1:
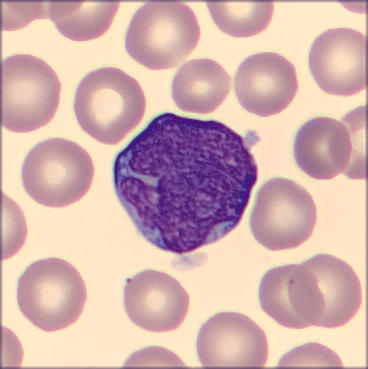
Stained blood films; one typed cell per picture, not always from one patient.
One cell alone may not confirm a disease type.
Lymphoblast.
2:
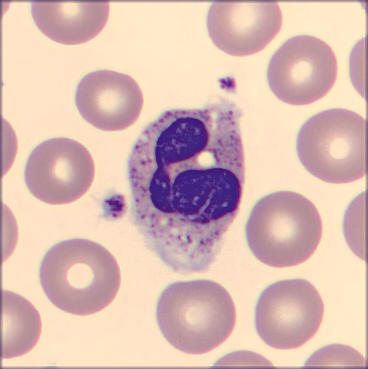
Neutrophil.
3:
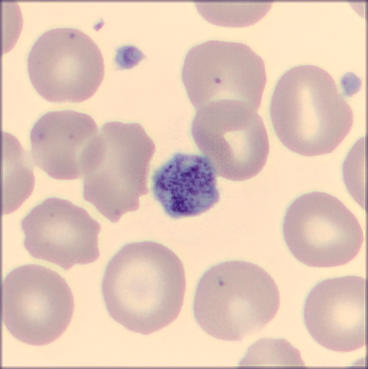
Giant platelet.